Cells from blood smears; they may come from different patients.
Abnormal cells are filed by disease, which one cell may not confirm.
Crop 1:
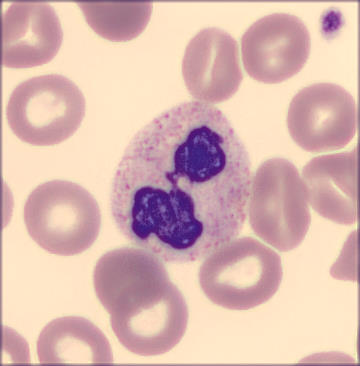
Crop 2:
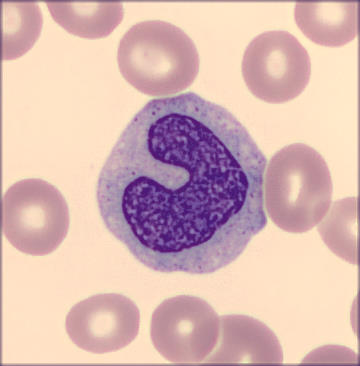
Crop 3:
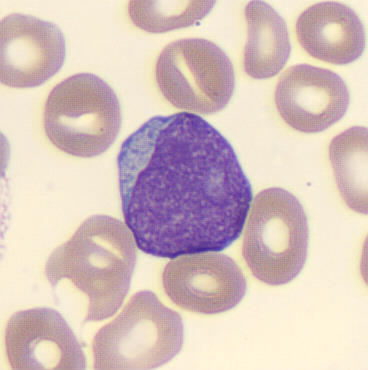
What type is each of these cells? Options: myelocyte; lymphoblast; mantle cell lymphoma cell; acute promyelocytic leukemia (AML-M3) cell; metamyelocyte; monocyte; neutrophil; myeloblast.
Crop 1: neutrophil
Crop 2: monocyte
Crop 3: mantle cell lymphoma cell